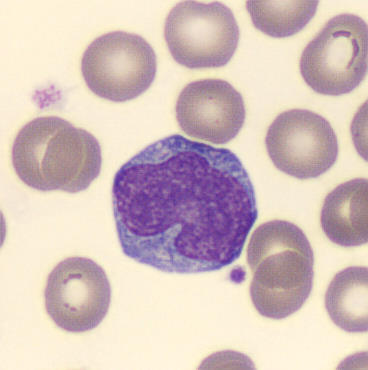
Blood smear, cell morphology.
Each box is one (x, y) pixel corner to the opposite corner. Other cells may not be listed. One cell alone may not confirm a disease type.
Hyperbasophilic/activated lymphocyte: (107, 128) to (259, 279)